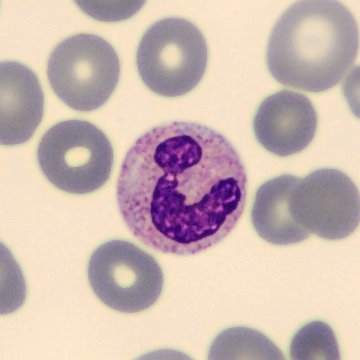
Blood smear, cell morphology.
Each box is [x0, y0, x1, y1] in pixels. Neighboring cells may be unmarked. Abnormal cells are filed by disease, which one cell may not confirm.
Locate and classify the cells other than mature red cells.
Neutrophil: [113, 118, 250, 258]